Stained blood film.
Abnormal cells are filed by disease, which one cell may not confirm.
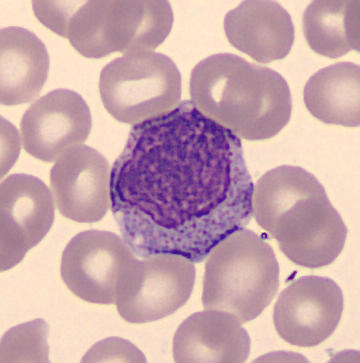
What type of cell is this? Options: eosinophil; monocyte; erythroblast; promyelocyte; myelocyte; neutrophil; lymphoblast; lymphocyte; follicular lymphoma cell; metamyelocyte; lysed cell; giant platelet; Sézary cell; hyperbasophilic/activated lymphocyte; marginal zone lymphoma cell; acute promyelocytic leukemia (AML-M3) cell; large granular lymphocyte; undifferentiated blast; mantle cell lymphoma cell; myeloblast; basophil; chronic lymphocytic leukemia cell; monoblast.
This is a myelocyte.